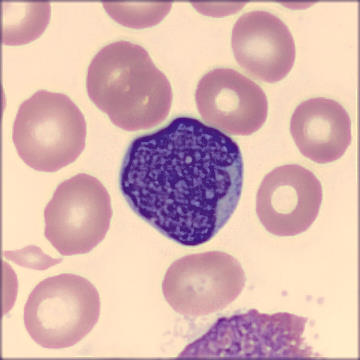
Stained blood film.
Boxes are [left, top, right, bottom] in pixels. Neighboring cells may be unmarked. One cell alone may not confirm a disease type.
[118, 114, 247, 248]: undifferentiated blast